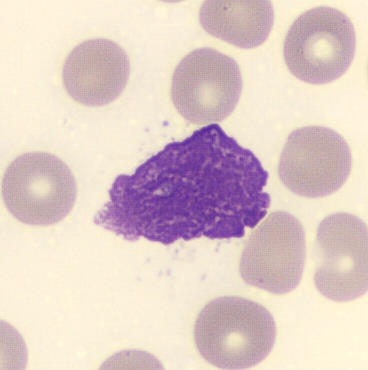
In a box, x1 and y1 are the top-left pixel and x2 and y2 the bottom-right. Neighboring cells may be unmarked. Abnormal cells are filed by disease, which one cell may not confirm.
Blood smear, cell morphology.
Lysed cell: x1=93 y1=121 x2=270 y2=249